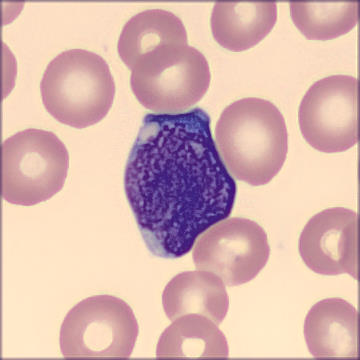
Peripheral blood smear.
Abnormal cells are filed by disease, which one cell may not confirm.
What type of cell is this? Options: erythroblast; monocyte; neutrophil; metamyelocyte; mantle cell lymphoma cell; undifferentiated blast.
The cell is an undifferentiated blast.